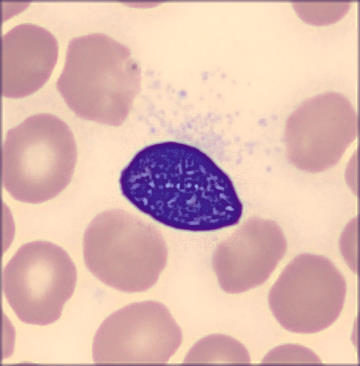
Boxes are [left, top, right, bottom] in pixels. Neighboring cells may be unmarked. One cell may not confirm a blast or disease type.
Blood smear, cell morphology.
[119, 137, 243, 234]: lysed cell